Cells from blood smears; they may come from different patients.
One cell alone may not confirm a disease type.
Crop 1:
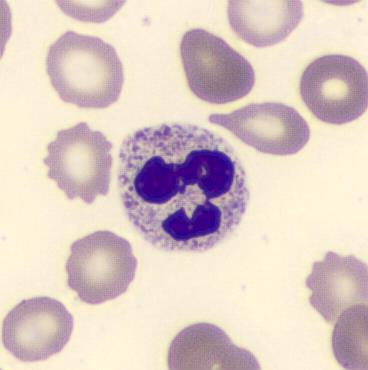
Neutrophil.
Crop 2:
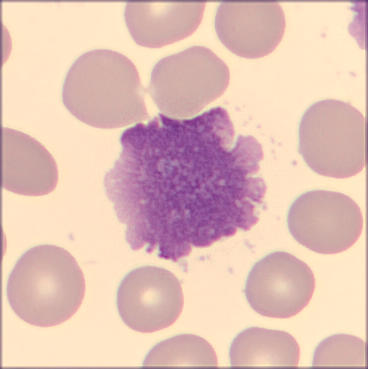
Lysed cell.
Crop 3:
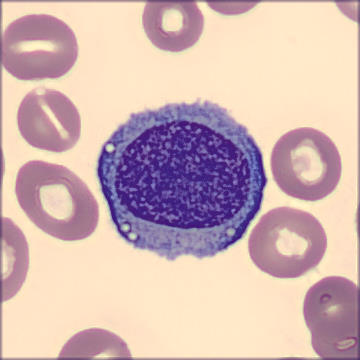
Mantle cell lymphoma cell.